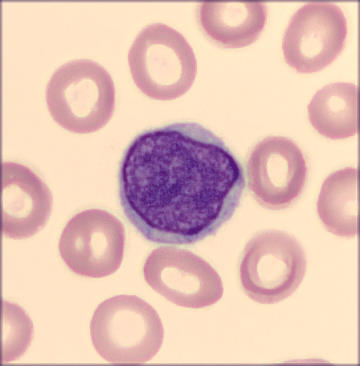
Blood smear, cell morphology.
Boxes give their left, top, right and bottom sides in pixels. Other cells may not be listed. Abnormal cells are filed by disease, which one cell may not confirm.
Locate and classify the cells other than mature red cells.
Chronic lymphocytic leukemia cell: left=116, top=121, right=245, bottom=246